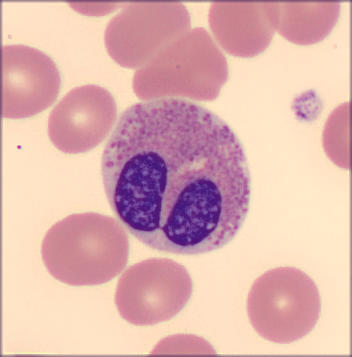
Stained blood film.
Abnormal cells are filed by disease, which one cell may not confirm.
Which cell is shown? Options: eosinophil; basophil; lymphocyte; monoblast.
This is an eosinophil.